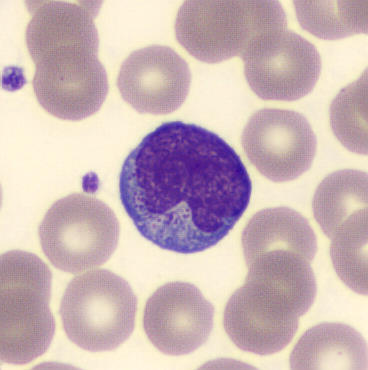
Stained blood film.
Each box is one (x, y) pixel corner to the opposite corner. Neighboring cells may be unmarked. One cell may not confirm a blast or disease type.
(116, 119) to (254, 257): hyperbasophilic/activated lymphocyte